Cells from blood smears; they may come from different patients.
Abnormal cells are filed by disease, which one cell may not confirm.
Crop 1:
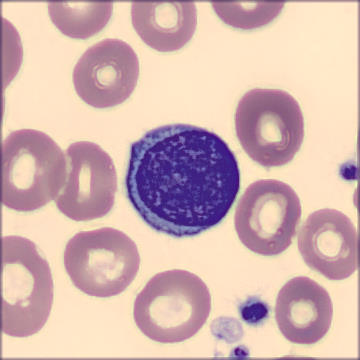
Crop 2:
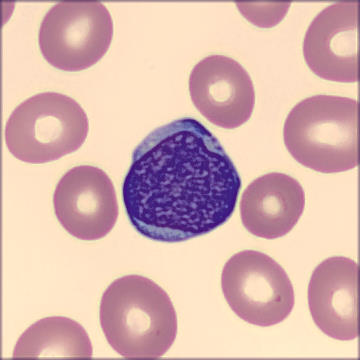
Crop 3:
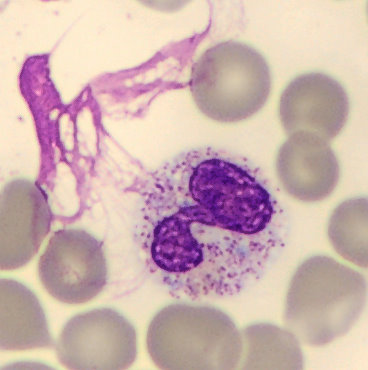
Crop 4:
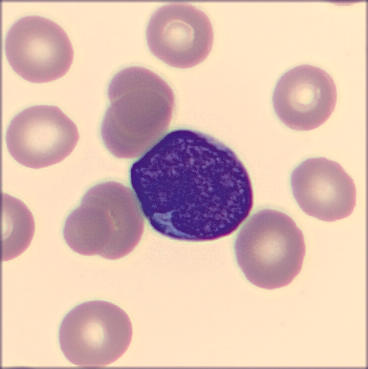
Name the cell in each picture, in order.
Crop 1: mantle cell lymphoma cell
Crop 2: undifferentiated blast
Crop 3: neutrophil
Crop 4: lymphoblast